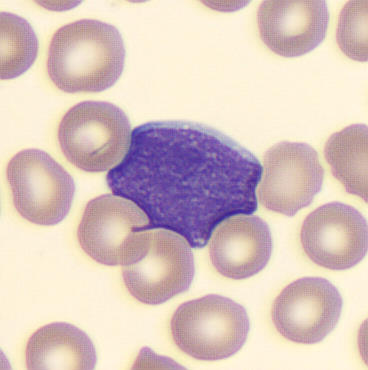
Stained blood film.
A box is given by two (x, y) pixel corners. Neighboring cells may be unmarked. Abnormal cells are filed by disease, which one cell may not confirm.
Mantle cell lymphoma cell: (105, 114)-(264, 250)